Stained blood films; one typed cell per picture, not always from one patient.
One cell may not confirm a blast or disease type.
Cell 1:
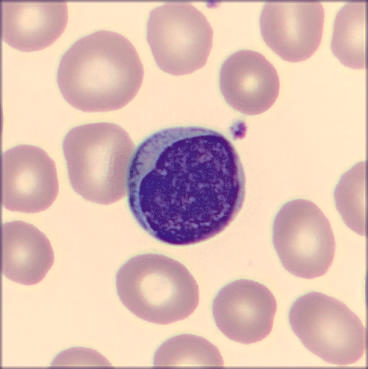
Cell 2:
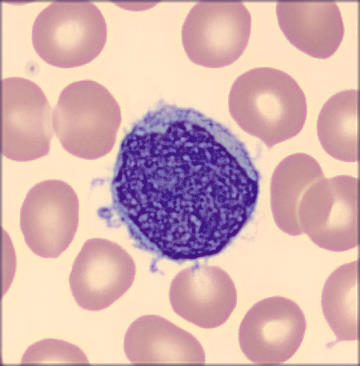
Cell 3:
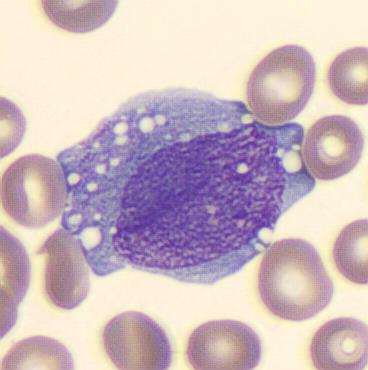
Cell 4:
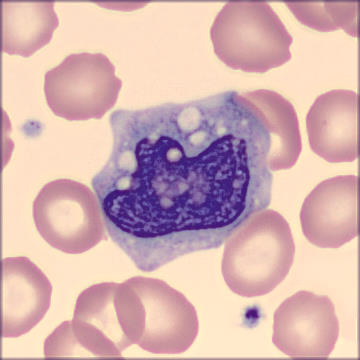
Cell 1: chronic lymphocytic leukemia cell
Cell 2: marginal zone lymphoma cell
Cell 3: monoblast
Cell 4: monocyte